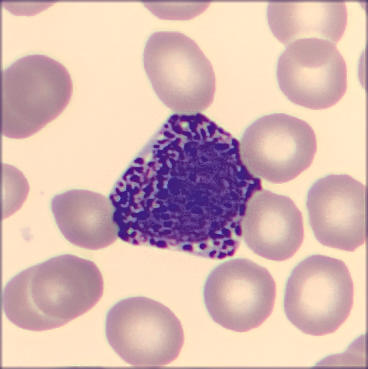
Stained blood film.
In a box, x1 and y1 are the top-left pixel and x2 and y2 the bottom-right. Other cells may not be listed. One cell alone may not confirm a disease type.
x1=104 y1=110 x2=259 y2=261: basophil